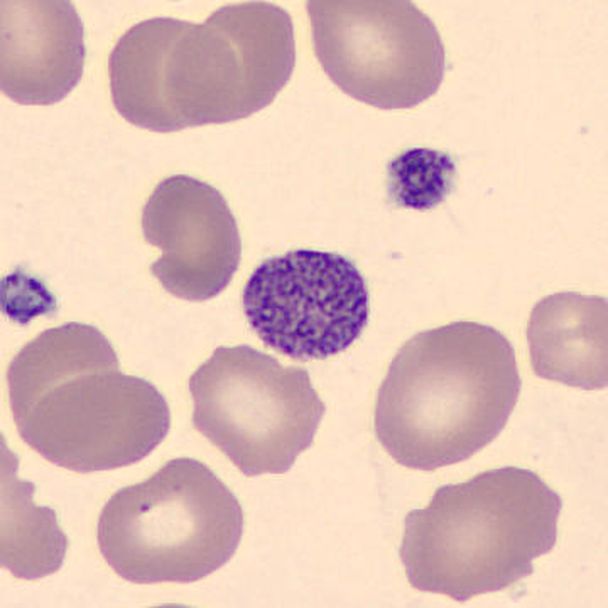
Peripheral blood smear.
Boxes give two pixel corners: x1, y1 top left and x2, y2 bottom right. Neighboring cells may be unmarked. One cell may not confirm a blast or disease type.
Giant platelet: x1=242 y1=248 x2=372 y2=362